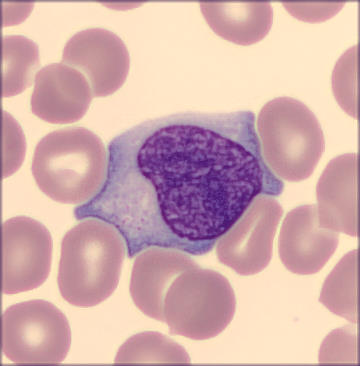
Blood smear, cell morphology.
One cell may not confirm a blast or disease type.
This is a hyperbasophilic/activated lymphocyte.